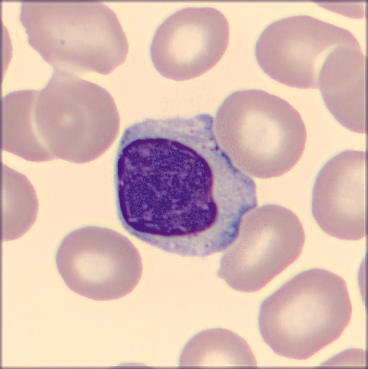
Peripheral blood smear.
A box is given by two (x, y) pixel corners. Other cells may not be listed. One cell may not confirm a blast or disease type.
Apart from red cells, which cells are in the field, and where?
Large granular lymphocyte: (111, 114)-(254, 261)